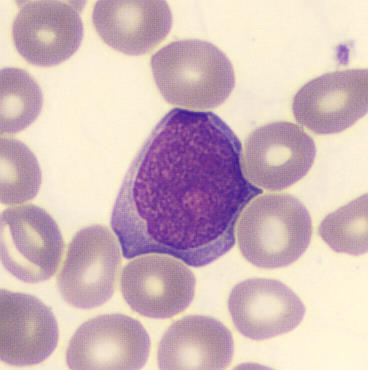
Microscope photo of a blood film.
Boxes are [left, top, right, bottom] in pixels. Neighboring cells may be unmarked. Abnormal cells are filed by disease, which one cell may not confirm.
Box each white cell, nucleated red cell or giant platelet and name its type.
Myeloblast: [106, 106, 257, 270]